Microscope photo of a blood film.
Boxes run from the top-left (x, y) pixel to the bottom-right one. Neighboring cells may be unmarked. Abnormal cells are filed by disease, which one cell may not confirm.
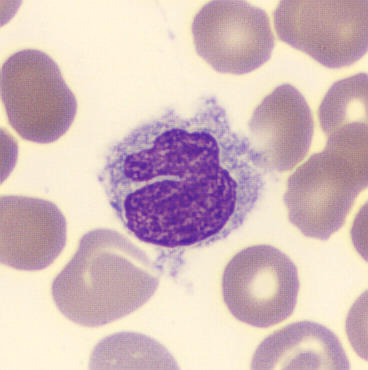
Monocyte: (98, 99) to (263, 254)